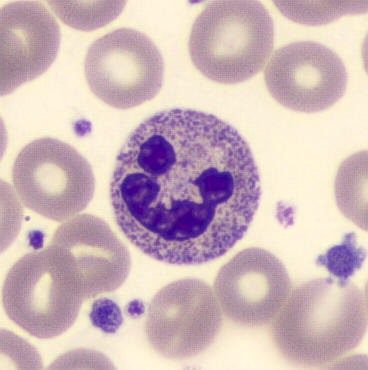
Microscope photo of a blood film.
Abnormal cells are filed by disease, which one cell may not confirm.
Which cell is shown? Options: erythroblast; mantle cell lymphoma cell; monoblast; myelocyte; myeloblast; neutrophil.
Neutrophil.